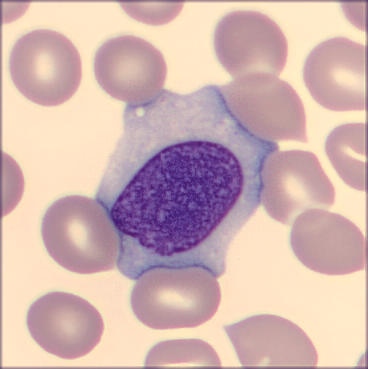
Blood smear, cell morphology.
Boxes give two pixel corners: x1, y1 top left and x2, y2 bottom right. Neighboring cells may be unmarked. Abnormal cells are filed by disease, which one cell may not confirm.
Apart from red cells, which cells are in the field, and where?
Hyperbasophilic/activated lymphocyte: x1=94 y1=83 x2=276 y2=282